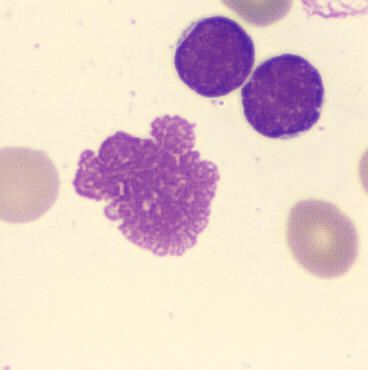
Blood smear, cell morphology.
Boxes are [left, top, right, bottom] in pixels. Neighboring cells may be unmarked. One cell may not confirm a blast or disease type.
3 cells are marked: chronic lymphocytic leukemia cell (2) and lysed cell (1).
Lysed cell: [72, 115, 221, 261]
Chronic lymphocytic leukemia cell: [145, 17, 244, 97]
Chronic lymphocytic leukemia cell: [240, 53, 317, 138]